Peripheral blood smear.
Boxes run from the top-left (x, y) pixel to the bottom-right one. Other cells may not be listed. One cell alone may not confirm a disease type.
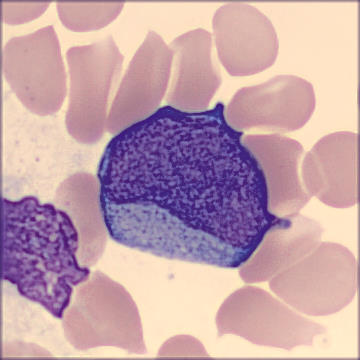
Myeloblast: (93, 101) to (272, 270)